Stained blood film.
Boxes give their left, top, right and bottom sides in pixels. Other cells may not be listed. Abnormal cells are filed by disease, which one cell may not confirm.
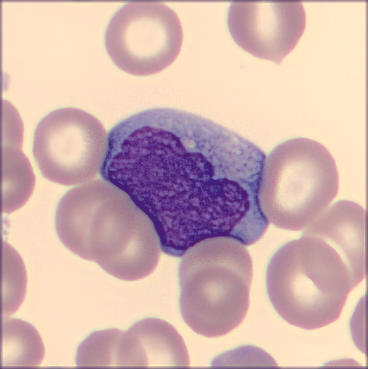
Hyperbasophilic/activated lymphocyte: left=99, top=104, right=269, bottom=258